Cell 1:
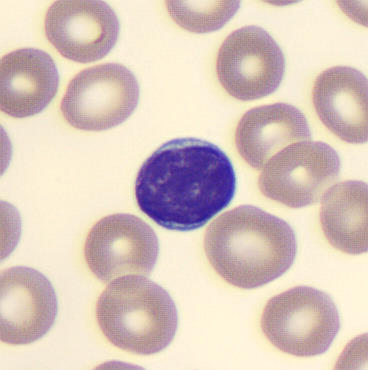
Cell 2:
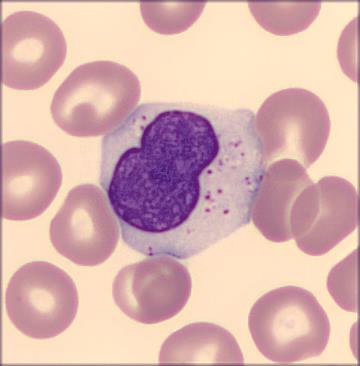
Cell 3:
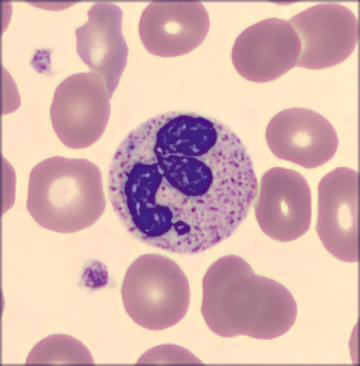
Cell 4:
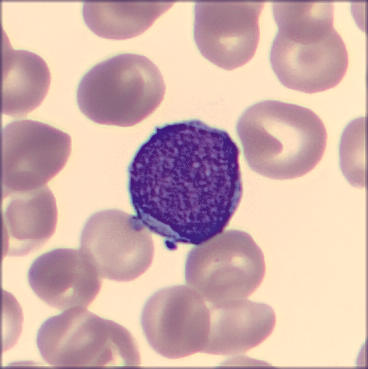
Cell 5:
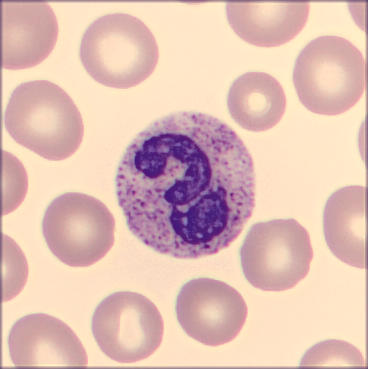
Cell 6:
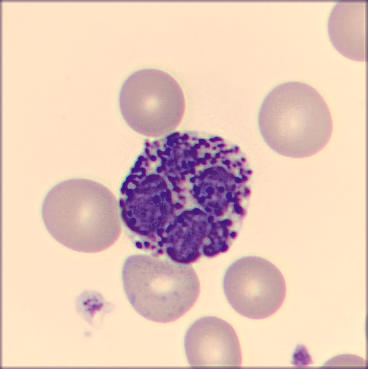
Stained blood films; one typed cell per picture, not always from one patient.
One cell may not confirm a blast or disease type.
Cell 1: chronic lymphocytic leukemia cell
Cell 2: large granular lymphocyte
Cell 3: neutrophil
Cell 4: undifferentiated blast
Cell 5: neutrophil
Cell 6: basophil